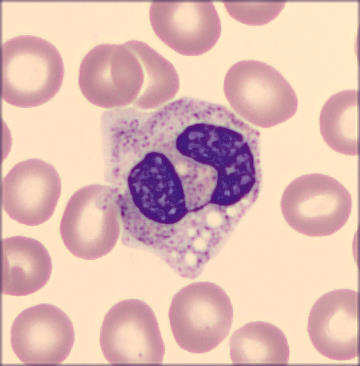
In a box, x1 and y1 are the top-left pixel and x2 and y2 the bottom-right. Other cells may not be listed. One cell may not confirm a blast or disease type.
Peripheral blood smear.
Neutrophil: x1=100 y1=95 x2=265 y2=278